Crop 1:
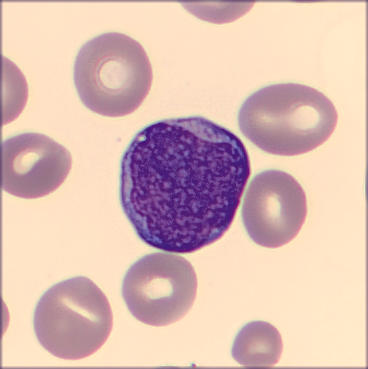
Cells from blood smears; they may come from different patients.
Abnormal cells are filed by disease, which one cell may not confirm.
Lymphoblast.
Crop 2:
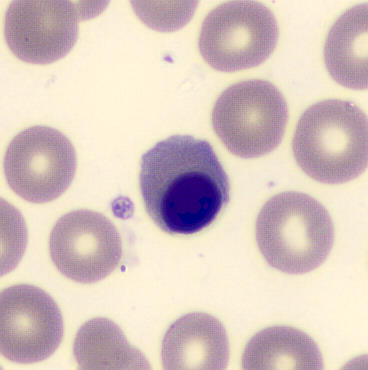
Erythroblast.
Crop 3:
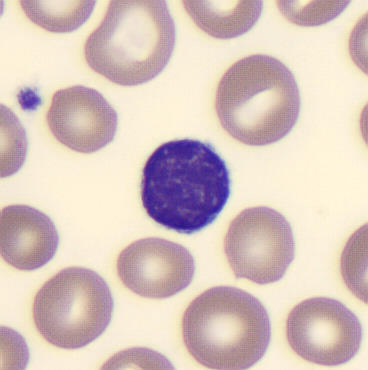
Chronic lymphocytic leukemia cell.
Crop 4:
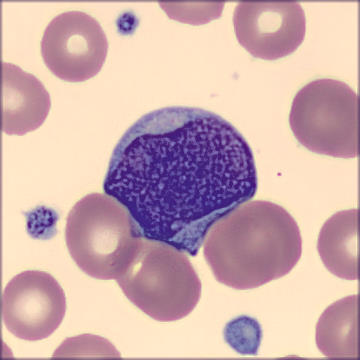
Myeloblast.
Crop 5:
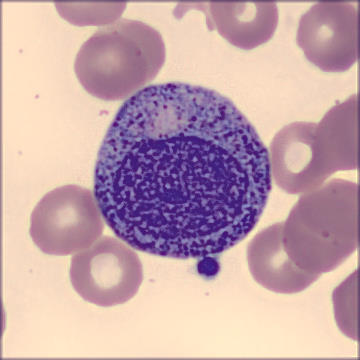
Promyelocyte.
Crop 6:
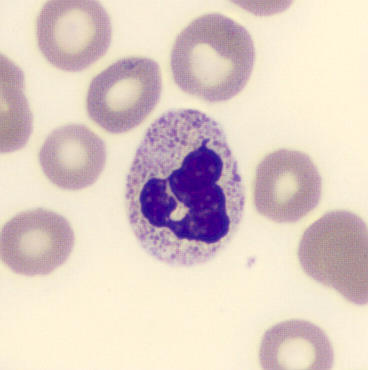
Neutrophil.